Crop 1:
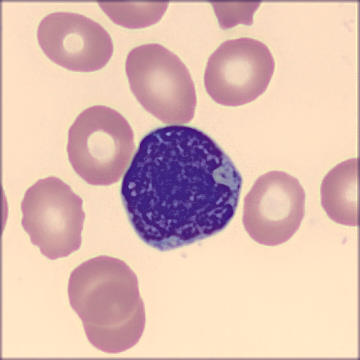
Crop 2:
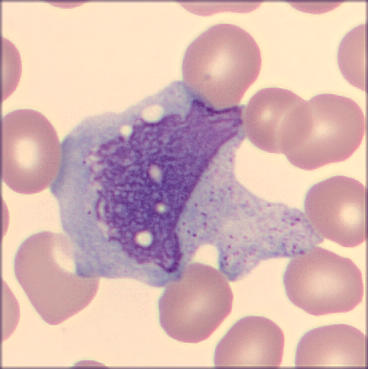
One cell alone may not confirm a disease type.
Separate pictures from peripheral blood smears.
Crop 1: undifferentiated blast
Crop 2: monocyte